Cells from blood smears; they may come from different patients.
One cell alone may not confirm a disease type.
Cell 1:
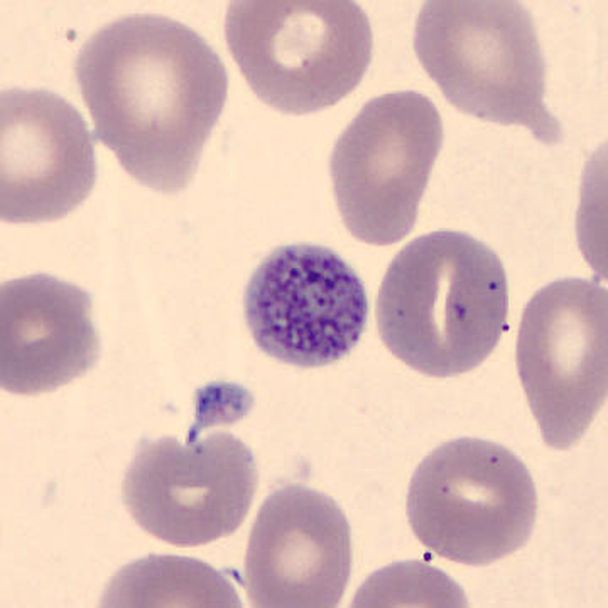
Giant platelet.
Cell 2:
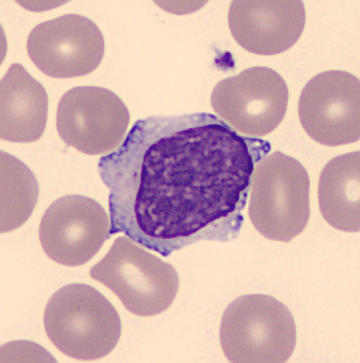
Large granular lymphocyte.